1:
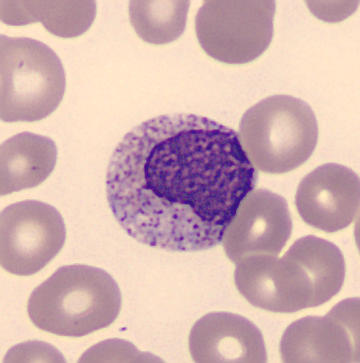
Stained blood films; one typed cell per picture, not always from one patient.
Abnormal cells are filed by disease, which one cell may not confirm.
Myelocyte.
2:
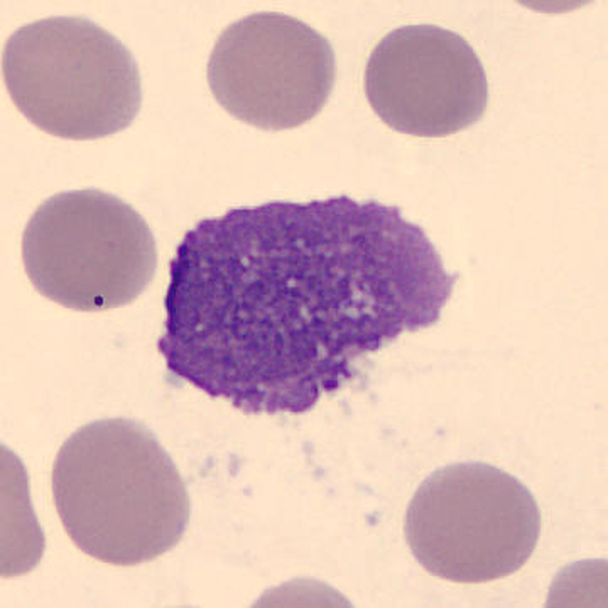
Lysed cell.
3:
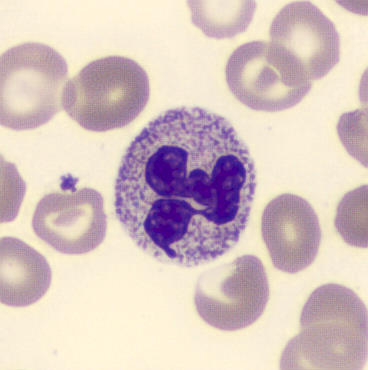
Neutrophil.
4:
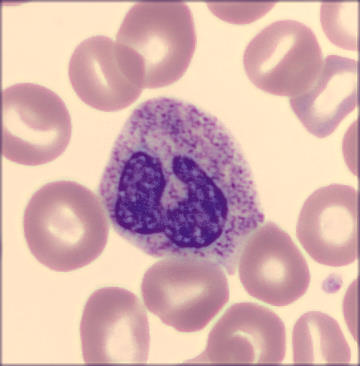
Neutrophil.
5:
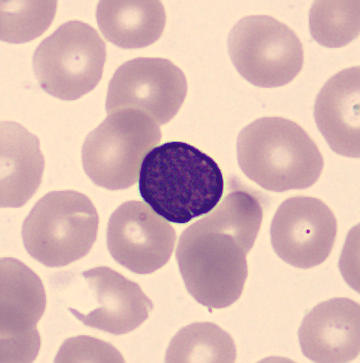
Follicular lymphoma cell.
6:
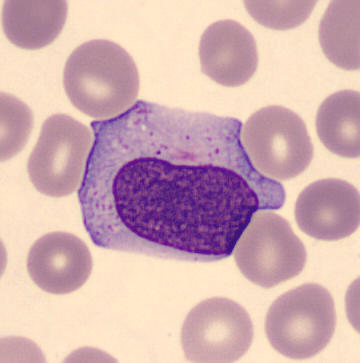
Large granular lymphocyte.